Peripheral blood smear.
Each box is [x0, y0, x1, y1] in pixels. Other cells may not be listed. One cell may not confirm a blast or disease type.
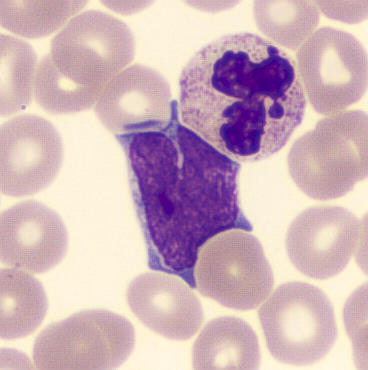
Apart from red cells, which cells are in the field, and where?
Follicular lymphoma cell: [123, 121, 249, 288]
Neutrophil: [167, 13, 315, 156]